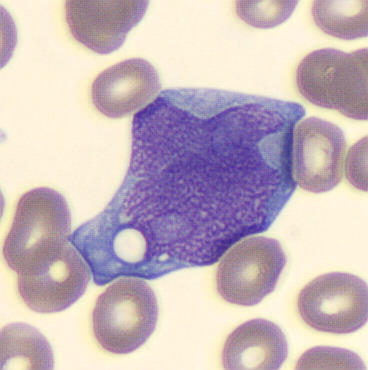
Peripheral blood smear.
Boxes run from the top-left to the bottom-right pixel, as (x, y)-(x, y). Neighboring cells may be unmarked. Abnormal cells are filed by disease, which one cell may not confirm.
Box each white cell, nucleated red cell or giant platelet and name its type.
Monoblast: (73, 81)-(309, 287)